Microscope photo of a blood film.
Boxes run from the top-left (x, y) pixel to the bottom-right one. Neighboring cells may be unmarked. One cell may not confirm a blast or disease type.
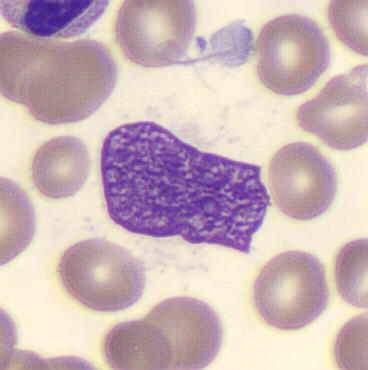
Lysed cell: (98, 119) to (270, 259)